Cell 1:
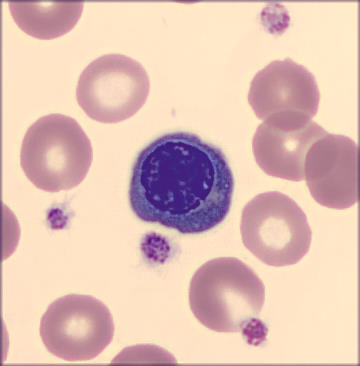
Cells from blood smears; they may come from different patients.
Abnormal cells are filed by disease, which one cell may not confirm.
Erythroblast.
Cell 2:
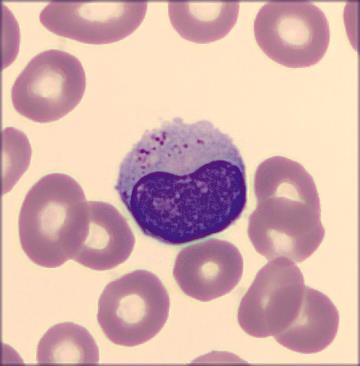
Large granular lymphocyte.
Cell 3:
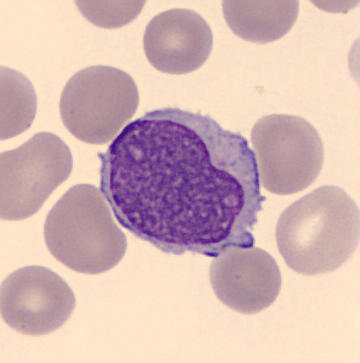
Mantle cell lymphoma cell.
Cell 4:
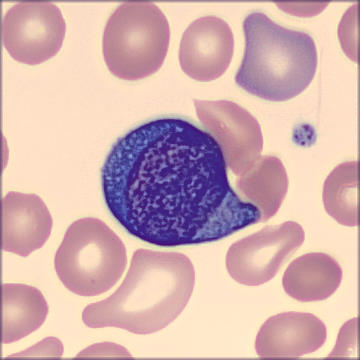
Lymphoblast.